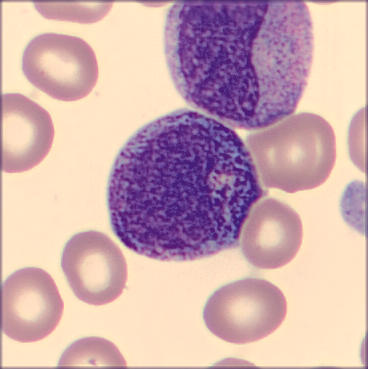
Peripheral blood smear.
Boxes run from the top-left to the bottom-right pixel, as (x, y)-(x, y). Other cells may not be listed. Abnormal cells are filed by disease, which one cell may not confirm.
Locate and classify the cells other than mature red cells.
Promyelocyte: (103, 108)-(261, 264)
Myelocyte: (156, 0)-(328, 128)